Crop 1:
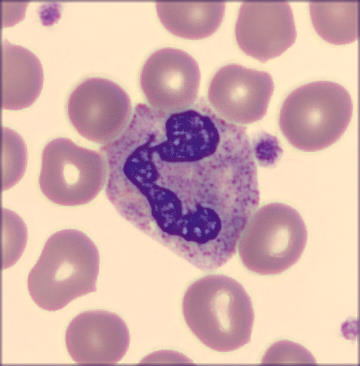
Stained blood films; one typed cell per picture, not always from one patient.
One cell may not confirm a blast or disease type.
Neutrophil.
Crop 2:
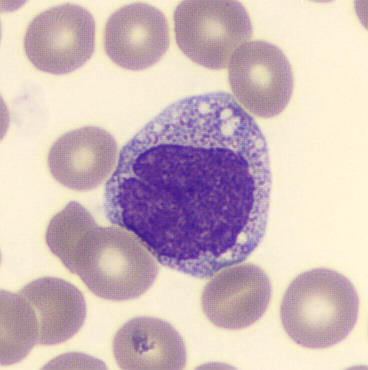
Monocyte.
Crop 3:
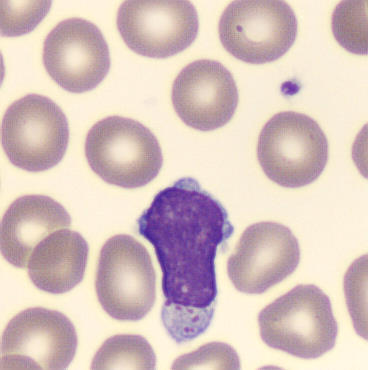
Large granular lymphocyte.